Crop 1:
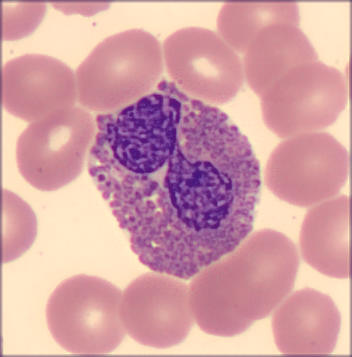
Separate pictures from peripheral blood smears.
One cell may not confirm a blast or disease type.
Eosinophil.
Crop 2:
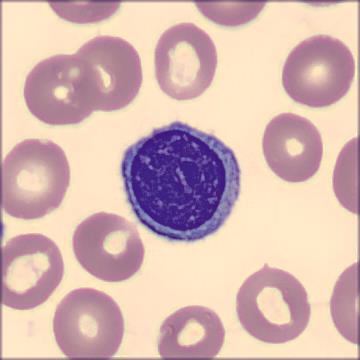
Mantle cell lymphoma cell.